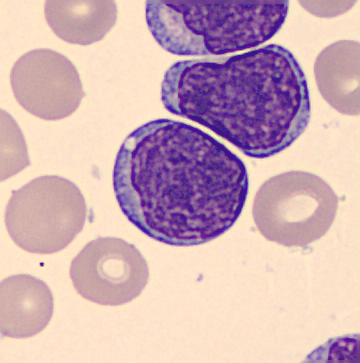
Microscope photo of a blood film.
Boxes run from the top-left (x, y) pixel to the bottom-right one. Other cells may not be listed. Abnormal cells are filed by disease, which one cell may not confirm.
Lymphoblast: (109, 117) to (249, 249)
Lymphoblast: (158, 45) to (308, 158)